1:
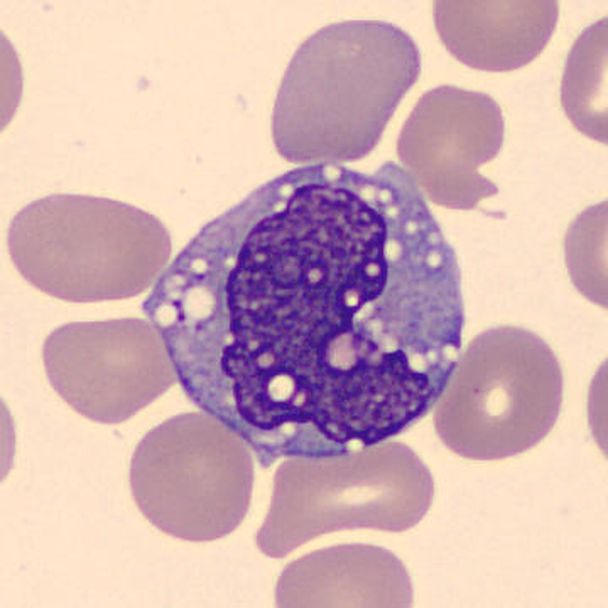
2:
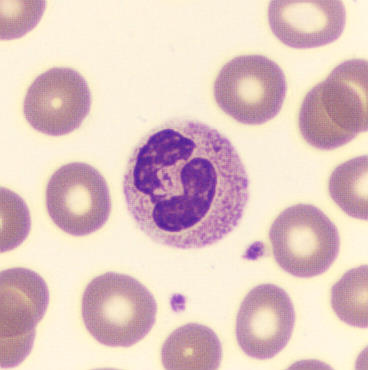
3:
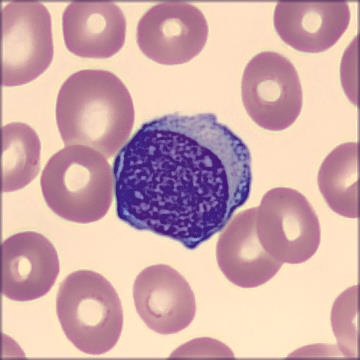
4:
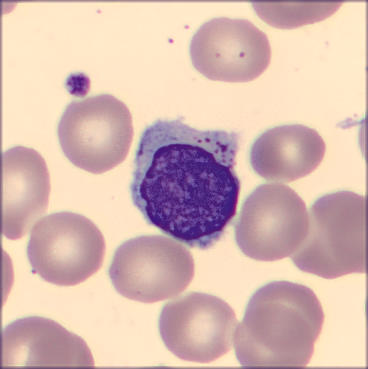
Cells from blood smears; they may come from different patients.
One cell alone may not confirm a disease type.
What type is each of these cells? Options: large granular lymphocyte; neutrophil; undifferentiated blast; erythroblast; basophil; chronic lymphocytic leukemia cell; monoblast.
1: monoblast
2: neutrophil
3: undifferentiated blast
4: large granular lymphocyte